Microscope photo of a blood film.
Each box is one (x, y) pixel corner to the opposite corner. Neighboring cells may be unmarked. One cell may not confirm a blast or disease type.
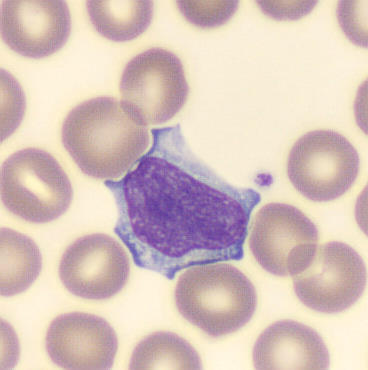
Hyperbasophilic/activated lymphocyte: (104, 124) to (261, 282)